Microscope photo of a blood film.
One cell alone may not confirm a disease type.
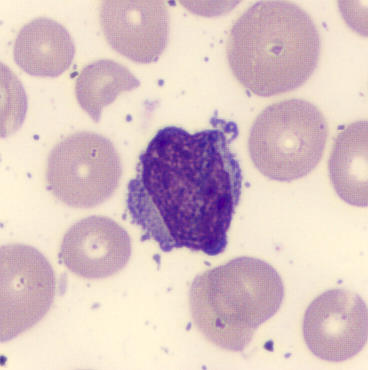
The cell is a lymphoblast.